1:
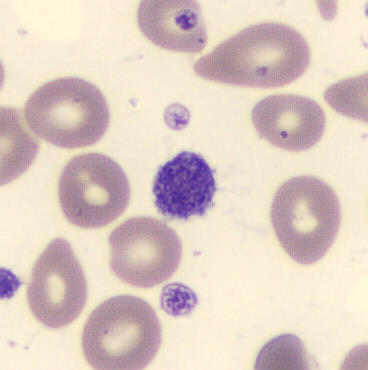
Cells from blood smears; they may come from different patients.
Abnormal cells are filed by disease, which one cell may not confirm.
Giant platelet.
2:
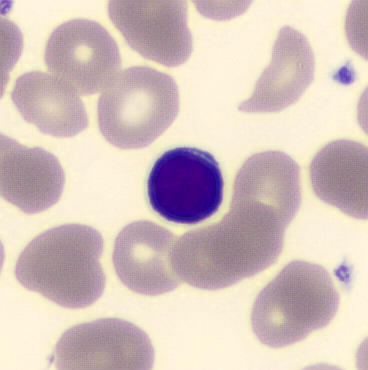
Chronic lymphocytic leukemia cell.